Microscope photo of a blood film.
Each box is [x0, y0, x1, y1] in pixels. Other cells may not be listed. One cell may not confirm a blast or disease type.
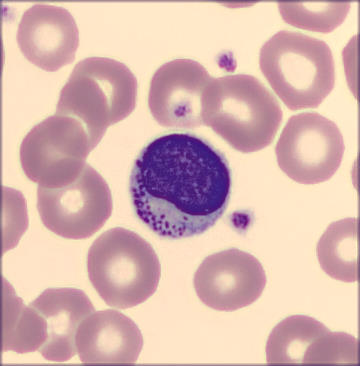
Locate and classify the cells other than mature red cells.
Large granular lymphocyte: [127, 132, 232, 239]